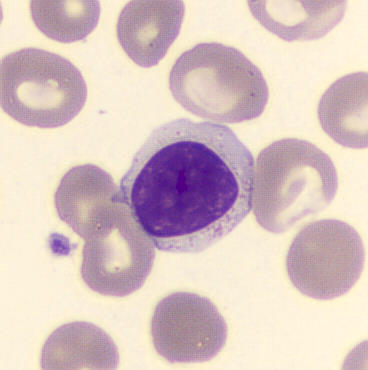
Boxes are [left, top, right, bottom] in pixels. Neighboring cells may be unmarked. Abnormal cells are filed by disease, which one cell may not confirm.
Microscope photo of a blood film.
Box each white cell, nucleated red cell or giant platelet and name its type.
Large granular lymphocyte: [115, 112, 249, 251]